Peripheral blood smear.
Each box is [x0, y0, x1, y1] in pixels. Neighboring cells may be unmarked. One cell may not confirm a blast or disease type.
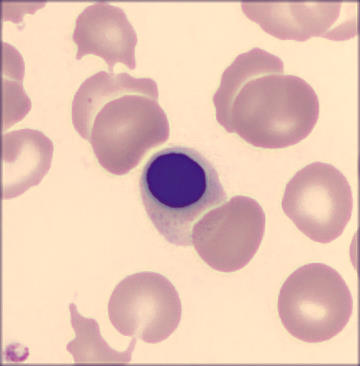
[139, 144, 223, 245]: erythroblast